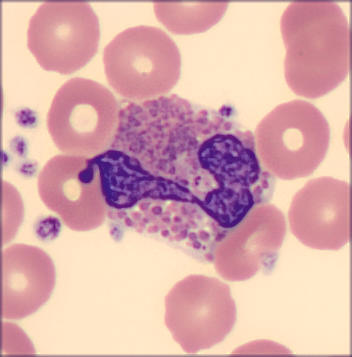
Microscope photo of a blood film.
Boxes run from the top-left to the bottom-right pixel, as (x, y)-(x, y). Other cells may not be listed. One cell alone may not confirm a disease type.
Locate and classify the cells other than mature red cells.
Eosinophil: (93, 91)-(271, 266)